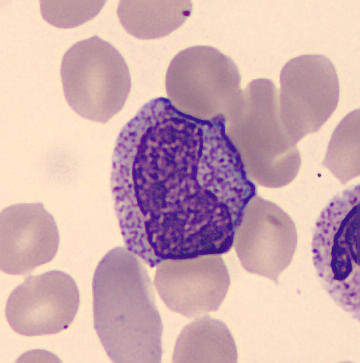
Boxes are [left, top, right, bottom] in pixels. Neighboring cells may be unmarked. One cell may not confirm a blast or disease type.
Blood smear, cell morphology.
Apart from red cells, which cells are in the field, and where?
Metamyelocyte: [107, 97, 254, 269]
Metamyelocyte: [307, 179, 360, 327]